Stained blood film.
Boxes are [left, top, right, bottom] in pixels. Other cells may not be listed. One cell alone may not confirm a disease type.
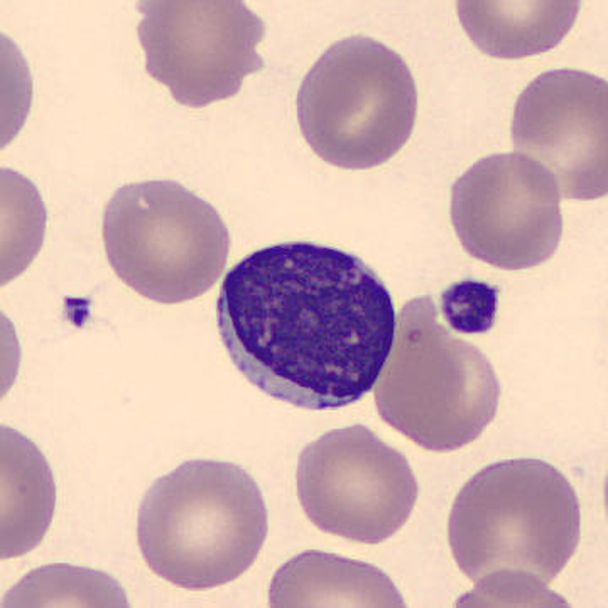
Lymphocyte: [215, 235, 397, 412]